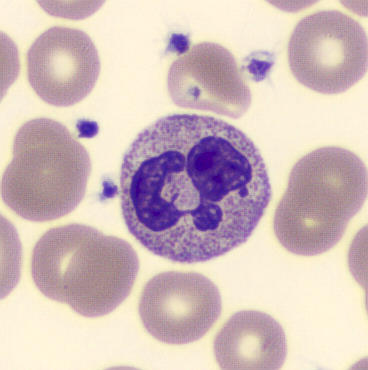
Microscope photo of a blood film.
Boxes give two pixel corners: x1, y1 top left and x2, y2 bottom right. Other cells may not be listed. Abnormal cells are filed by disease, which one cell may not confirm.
x1=117 y1=111 x2=273 y2=266: neutrophil